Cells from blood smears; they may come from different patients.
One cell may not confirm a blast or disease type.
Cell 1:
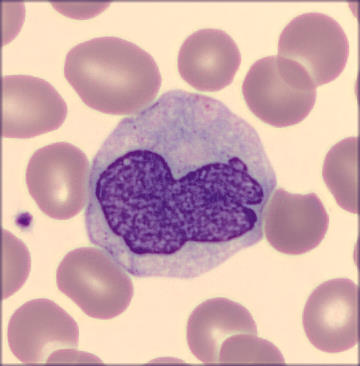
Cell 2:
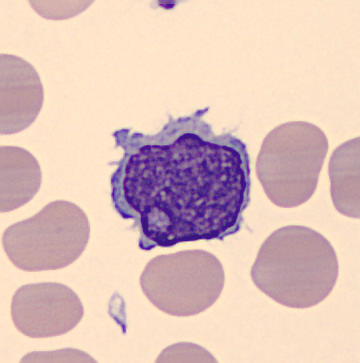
Cell 1: monocyte
Cell 2: mantle cell lymphoma cell